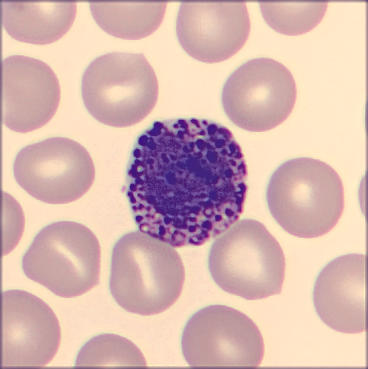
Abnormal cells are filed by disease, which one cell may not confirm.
Peripheral blood smear.
Classified as a basophil.